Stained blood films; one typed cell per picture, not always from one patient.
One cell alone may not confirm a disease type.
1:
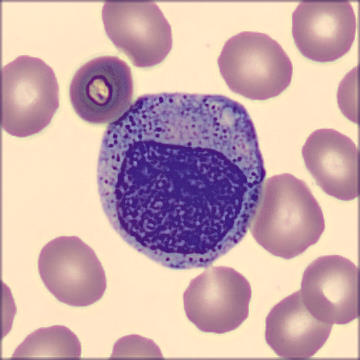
Acute promyelocytic leukemia (AML-M3) cell.
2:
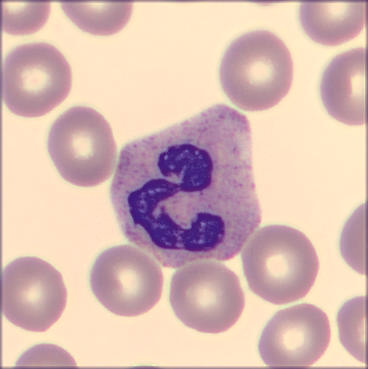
Neutrophil.
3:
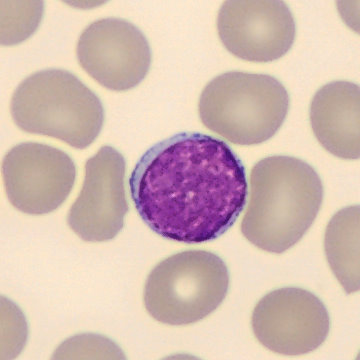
Chronic lymphocytic leukemia cell.